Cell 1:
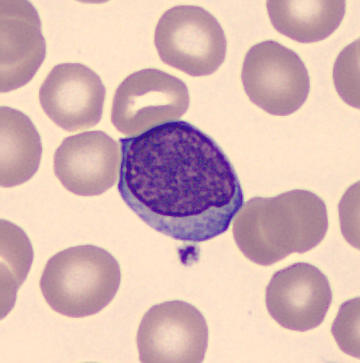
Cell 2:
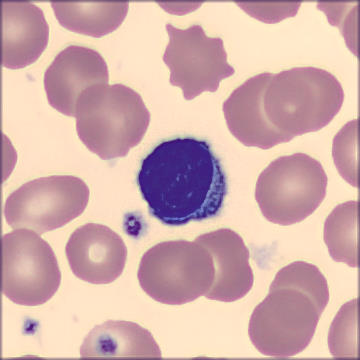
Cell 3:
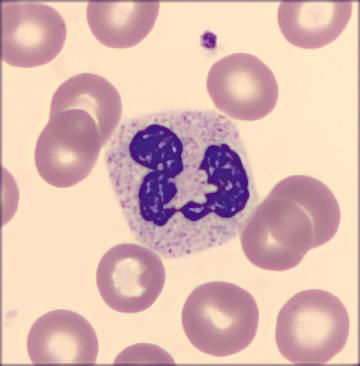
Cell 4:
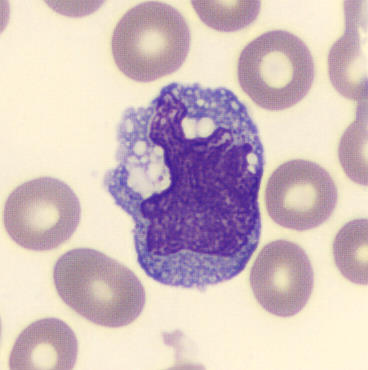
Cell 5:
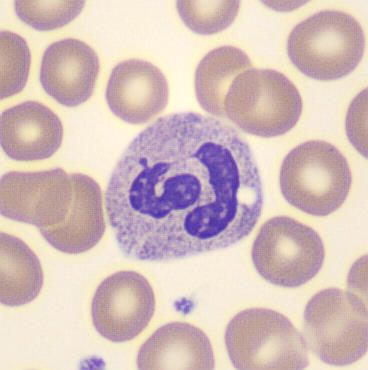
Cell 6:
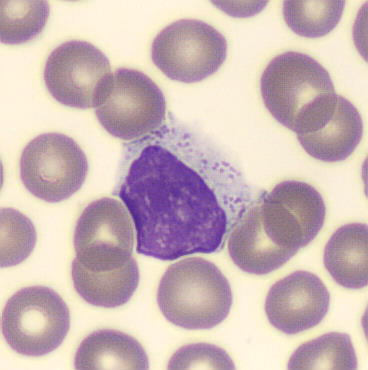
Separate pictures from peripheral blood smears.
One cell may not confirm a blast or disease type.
Cell 1: hyperbasophilic/activated lymphocyte
Cell 2: chronic lymphocytic leukemia cell
Cell 3: neutrophil
Cell 4: monocyte
Cell 5: neutrophil
Cell 6: large granular lymphocyte